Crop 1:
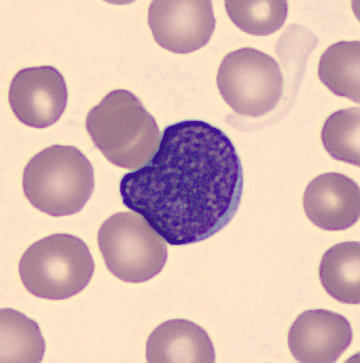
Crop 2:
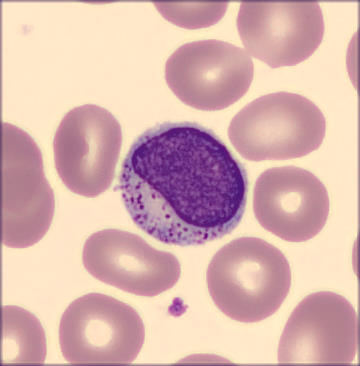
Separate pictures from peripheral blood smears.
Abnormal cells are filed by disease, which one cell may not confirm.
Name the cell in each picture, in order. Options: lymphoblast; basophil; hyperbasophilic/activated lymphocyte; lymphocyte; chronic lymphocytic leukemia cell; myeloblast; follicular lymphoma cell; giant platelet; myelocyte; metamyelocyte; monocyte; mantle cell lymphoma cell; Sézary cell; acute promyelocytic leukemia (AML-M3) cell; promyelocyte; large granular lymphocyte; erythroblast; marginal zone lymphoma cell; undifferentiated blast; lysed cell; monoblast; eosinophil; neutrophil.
Crop 1: lymphoblast
Crop 2: large granular lymphocyte